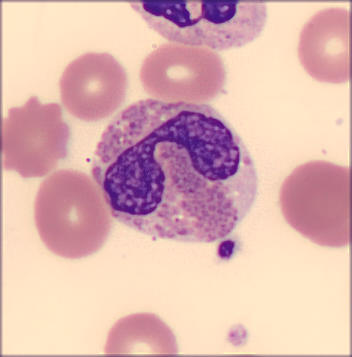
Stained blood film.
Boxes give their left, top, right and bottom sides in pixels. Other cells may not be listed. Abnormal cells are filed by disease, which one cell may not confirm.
left=89, top=96, right=257, bottom=245: eosinophil
left=122, top=0, right=272, bottom=52: eosinophil